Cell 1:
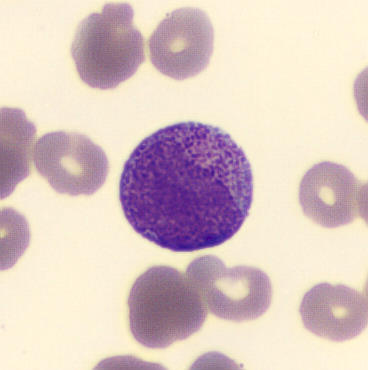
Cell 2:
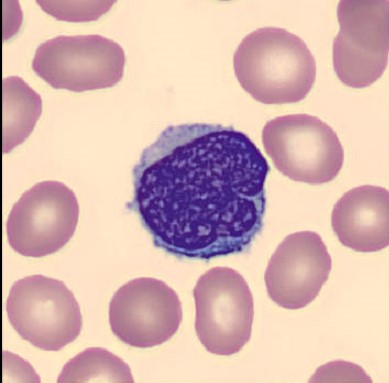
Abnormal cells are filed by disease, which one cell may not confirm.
Cells from blood smears; they may come from different patients.
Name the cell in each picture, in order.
Cell 1: acute promyelocytic leukemia (AML-M3) cell
Cell 2: mantle cell lymphoma cell